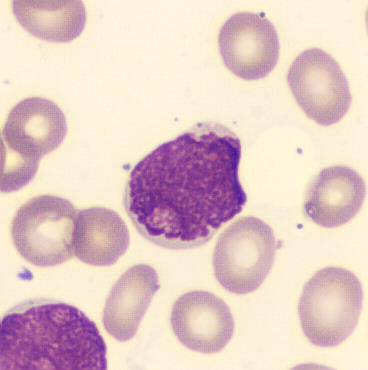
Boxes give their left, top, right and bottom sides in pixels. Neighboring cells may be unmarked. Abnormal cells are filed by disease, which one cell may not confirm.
Stained blood film.
left=0, top=301, right=110, bottom=359: lymphoblast
left=123, top=121, right=248, bottom=251: lymphoblast